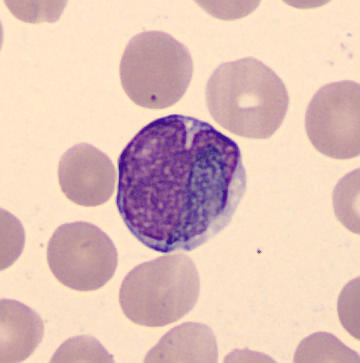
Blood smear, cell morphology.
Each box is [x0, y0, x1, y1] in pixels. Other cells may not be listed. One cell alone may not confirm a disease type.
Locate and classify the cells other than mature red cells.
Mantle cell lymphoma cell: [112, 112, 248, 256]